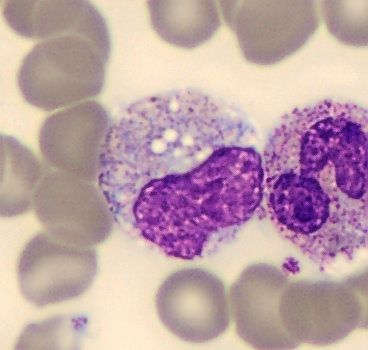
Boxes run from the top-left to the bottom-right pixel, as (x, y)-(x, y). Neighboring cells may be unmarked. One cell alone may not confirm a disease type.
Microscope photo of a blood film.
Metamyelocyte: (97, 85)-(264, 264)
Neutrophil: (263, 99)-(368, 274)